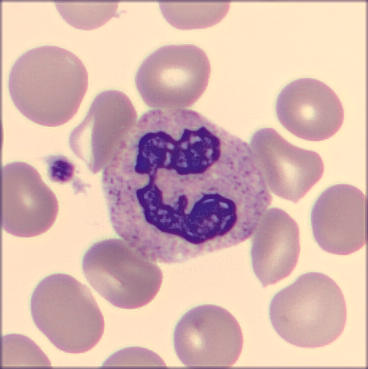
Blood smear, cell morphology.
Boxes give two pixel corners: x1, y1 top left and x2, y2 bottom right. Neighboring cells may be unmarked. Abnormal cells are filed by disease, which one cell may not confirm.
Neutrophil: x1=100 y1=106 x2=268 y2=264